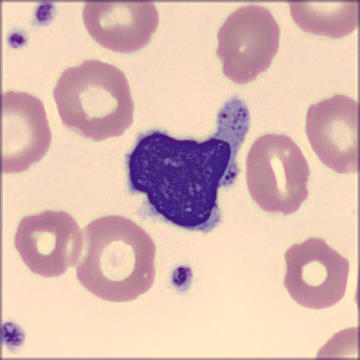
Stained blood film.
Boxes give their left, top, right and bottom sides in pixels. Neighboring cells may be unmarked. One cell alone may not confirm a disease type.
left=124, top=85, right=245, bottom=196: large granular lymphocyte